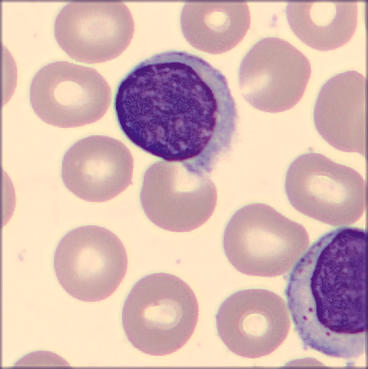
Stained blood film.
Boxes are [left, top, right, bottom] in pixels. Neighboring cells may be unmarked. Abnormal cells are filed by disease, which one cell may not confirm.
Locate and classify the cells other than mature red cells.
Chronic lymphocytic leukemia cell: [113, 47, 239, 174]
Large granular lymphocyte: [277, 203, 368, 358]